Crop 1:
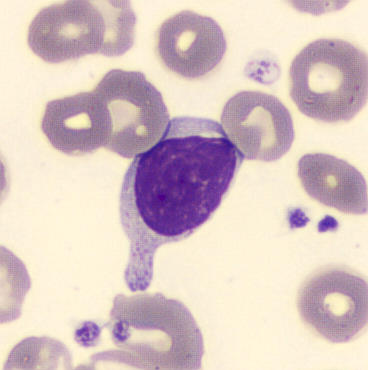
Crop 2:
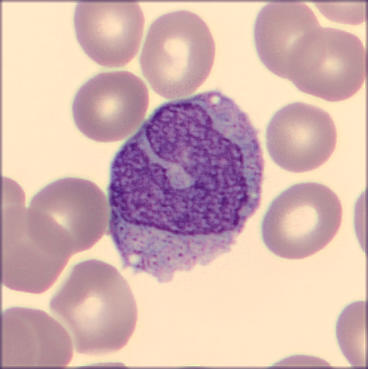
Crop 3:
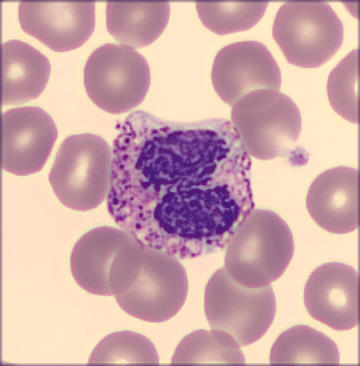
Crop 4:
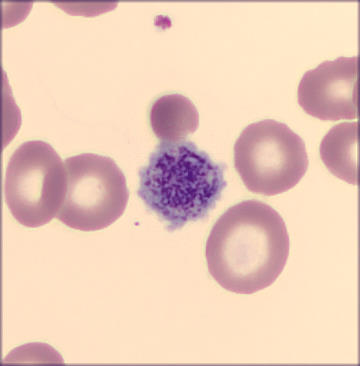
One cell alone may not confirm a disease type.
Separate pictures from peripheral blood smears.
Crop 1: lymphocyte
Crop 2: monocyte
Crop 3: basophil
Crop 4: giant platelet